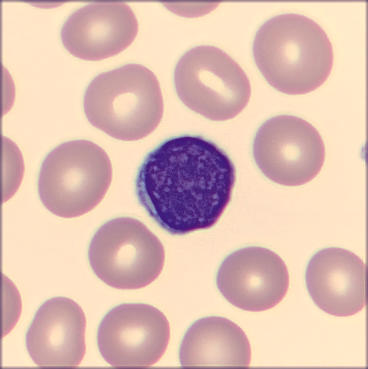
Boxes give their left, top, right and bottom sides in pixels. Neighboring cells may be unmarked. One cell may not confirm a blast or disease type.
Blood smear, cell morphology.
Lymphocyte: left=134, top=132, right=236, bottom=235